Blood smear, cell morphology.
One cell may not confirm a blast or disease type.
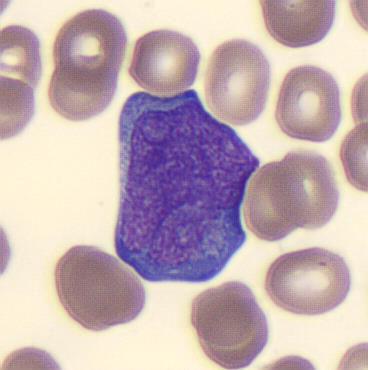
Myeloblast.